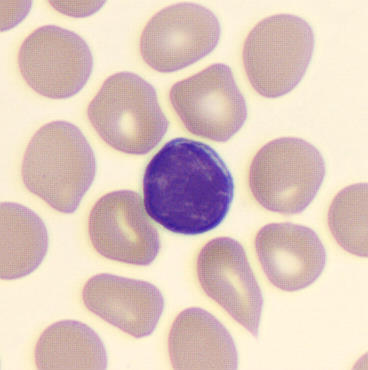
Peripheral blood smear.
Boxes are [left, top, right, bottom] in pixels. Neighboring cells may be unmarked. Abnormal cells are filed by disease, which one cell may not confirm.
Chronic lymphocytic leukemia cell: [142, 135, 237, 238]